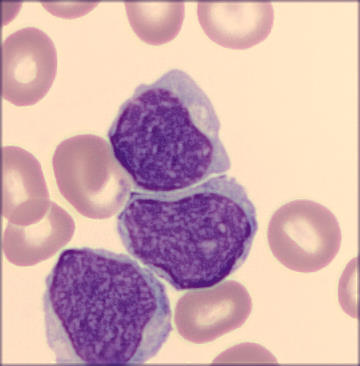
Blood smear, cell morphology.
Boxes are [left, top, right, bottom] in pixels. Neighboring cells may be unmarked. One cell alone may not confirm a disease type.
3 cells are marked: chronic lymphocytic leukemia cell (3).
Chronic lymphocytic leukemia cell: [33, 243, 166, 357]
Chronic lymphocytic leukemia cell: [107, 68, 227, 196]
Chronic lymphocytic leukemia cell: [115, 168, 257, 290]